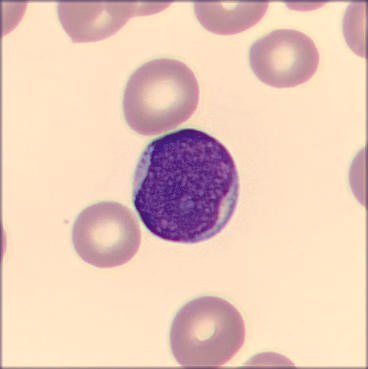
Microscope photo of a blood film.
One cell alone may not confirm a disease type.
Lymphoblast.